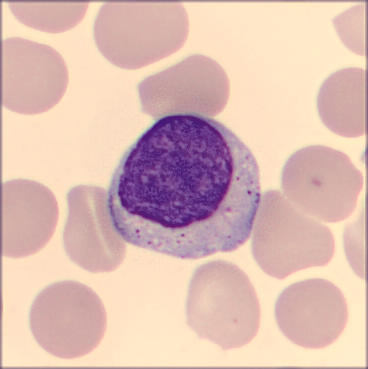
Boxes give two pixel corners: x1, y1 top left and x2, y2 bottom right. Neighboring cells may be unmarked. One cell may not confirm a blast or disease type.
Stained blood film.
Large granular lymphocyte: x1=105 y1=113 x2=261 y2=262